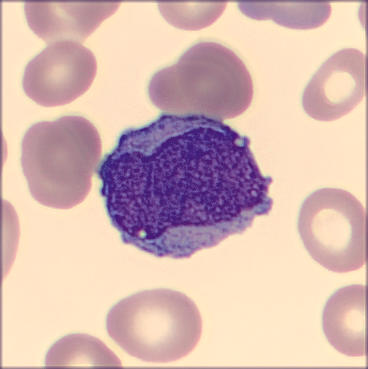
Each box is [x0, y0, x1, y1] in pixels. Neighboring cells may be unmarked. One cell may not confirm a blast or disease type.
Microscope photo of a blood film.
Acute promyelocytic leukemia (AML-M3) cell: [95, 111, 269, 262]